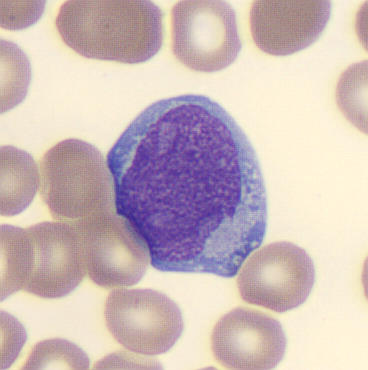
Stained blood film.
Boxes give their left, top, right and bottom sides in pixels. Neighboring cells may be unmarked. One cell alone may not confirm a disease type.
left=103, top=90, right=273, bottom=280: undifferentiated blast